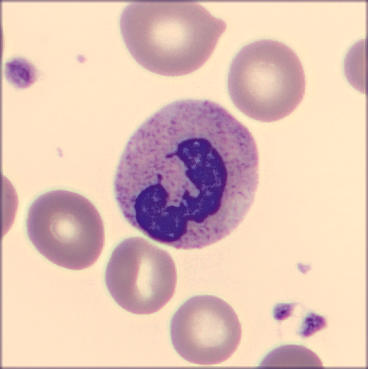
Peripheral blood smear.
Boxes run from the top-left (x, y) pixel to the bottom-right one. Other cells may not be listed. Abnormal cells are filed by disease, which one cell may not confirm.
Neutrophil: (113, 98) to (259, 251)